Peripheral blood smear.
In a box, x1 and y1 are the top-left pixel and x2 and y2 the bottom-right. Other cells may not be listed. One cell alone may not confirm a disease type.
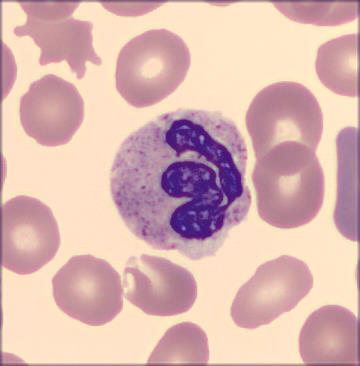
x1=108 y1=107 x2=250 y2=260: neutrophil